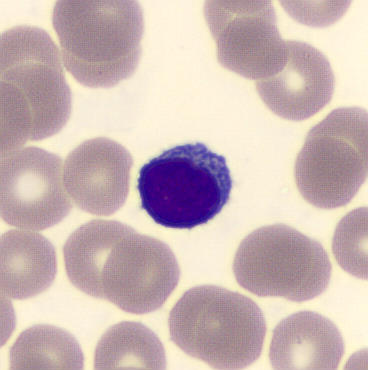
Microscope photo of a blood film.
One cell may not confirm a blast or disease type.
The cell is a large granular lymphocyte.